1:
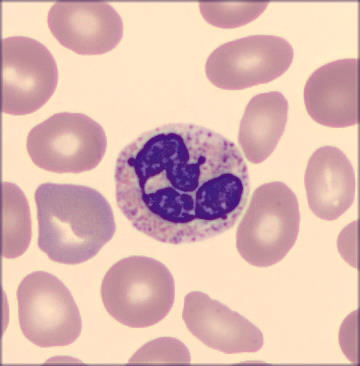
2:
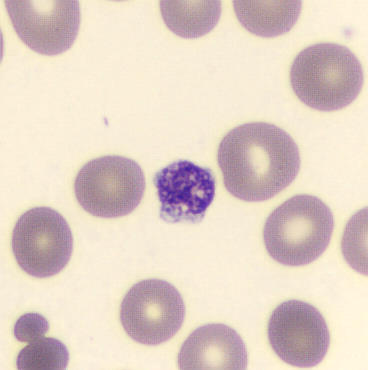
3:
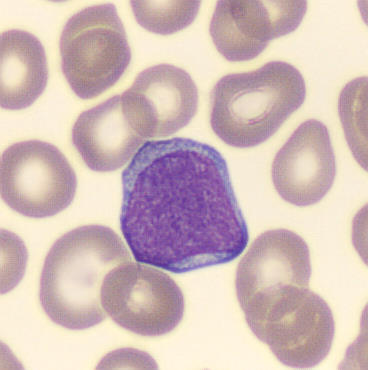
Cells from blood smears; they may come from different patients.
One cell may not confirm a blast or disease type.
1: neutrophil
2: giant platelet
3: undifferentiated blast